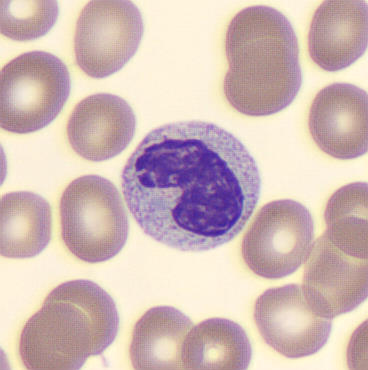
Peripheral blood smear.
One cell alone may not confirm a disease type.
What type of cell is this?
This is a metamyelocyte.